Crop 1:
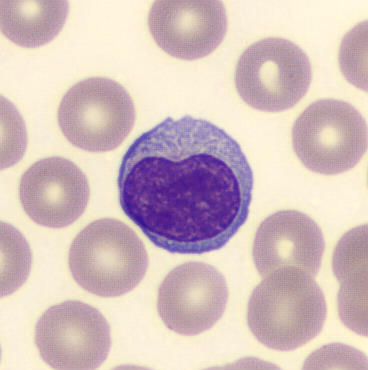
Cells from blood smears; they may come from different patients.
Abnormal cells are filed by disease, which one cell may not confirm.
Hyperbasophilic/activated lymphocyte.
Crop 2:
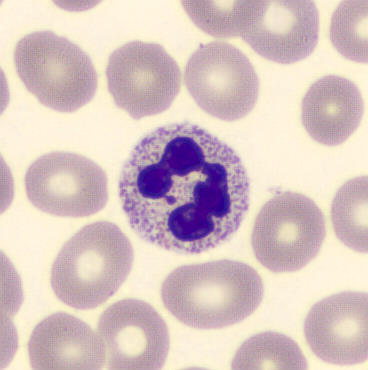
Neutrophil.
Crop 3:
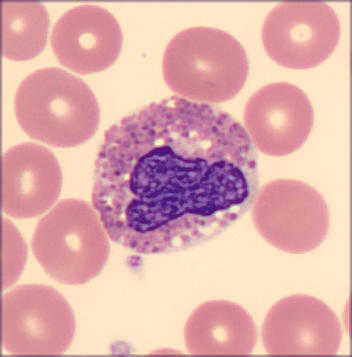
Eosinophil.
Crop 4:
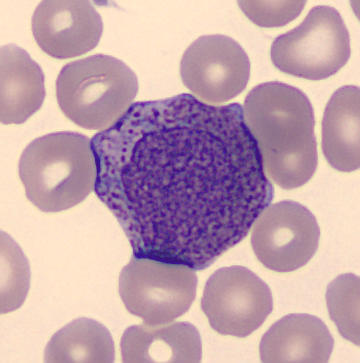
Promyelocyte.